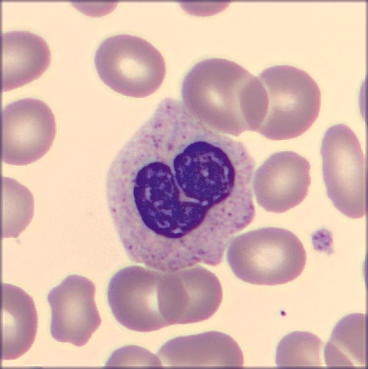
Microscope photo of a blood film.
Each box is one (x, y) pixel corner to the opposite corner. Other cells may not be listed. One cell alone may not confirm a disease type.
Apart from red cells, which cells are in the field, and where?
Neutrophil: (103, 100) to (256, 274)